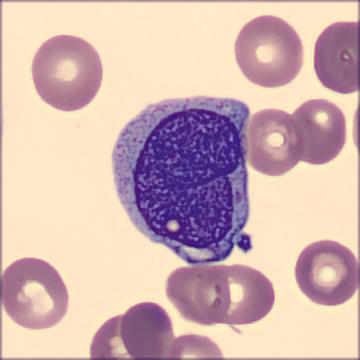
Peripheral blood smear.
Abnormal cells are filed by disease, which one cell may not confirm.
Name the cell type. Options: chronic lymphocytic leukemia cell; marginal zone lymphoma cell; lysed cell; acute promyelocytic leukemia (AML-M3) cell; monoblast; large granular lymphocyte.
Acute promyelocytic leukemia (AML-M3) cell.